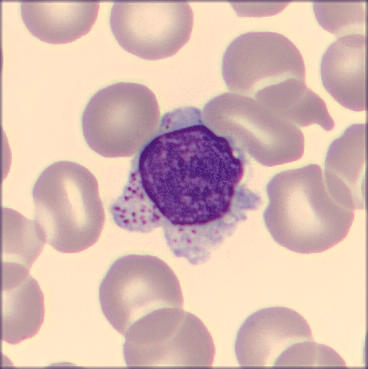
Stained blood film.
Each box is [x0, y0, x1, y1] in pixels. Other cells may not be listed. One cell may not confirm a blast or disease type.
[126, 106, 256, 264]: large granular lymphocyte